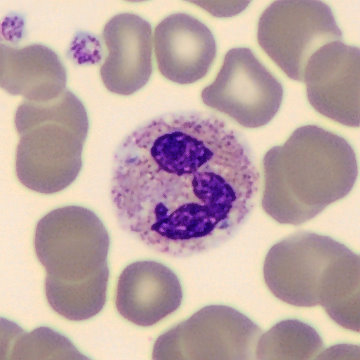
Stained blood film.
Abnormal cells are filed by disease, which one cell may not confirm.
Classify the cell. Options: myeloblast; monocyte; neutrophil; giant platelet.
This is a neutrophil.